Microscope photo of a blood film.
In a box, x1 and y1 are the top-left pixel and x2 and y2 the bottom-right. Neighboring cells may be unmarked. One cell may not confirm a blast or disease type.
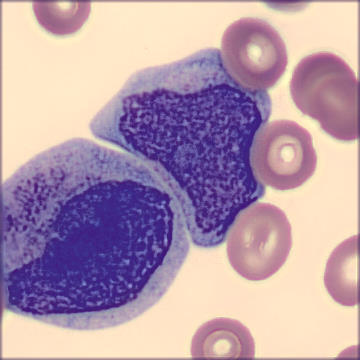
x1=4 y1=142 x2=183 y2=328: acute promyelocytic leukemia (AML-M3) cell
x1=96 y1=54 x2=269 y2=247: acute promyelocytic leukemia (AML-M3) cell